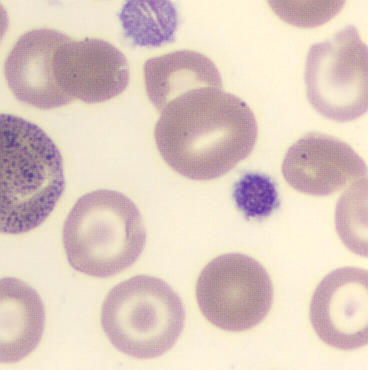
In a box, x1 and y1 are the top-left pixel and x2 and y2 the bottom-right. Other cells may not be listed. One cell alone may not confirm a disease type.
Stained blood film.
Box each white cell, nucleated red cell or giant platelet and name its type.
Giant platelet: x1=218 y1=150 x2=284 y2=276